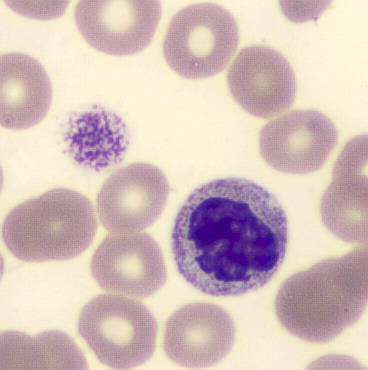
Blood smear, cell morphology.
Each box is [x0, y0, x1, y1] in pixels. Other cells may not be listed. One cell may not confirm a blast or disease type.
Giant platelet: [41, 65, 163, 188]